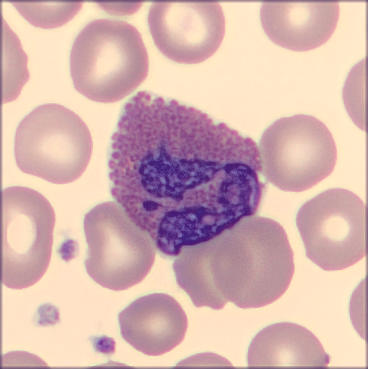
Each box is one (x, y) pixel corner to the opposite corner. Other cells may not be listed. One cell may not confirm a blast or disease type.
Stained blood film.
Eosinophil: (104, 91) to (263, 257)